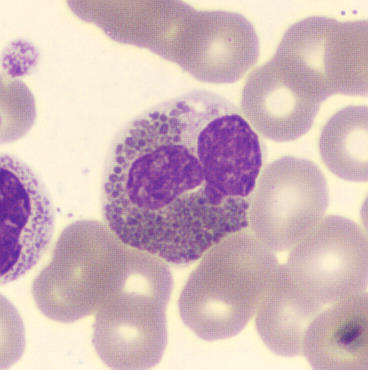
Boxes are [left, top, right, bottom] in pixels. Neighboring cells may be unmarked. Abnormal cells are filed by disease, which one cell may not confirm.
Stained blood film.
Eosinophil: [97, 89, 264, 266]